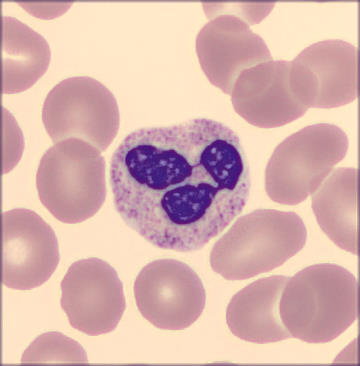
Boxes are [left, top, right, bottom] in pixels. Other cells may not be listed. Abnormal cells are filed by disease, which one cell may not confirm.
Peripheral blood smear.
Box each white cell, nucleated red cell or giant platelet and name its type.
Neutrophil: [108, 116, 251, 255]